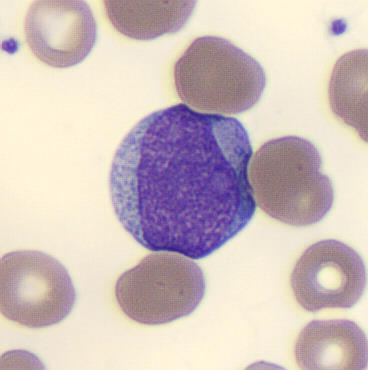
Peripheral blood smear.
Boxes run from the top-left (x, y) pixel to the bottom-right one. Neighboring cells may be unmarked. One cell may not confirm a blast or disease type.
(105, 101) to (258, 261): myeloblast